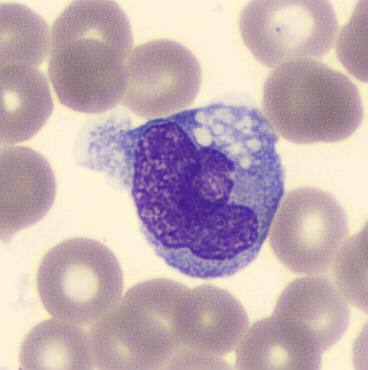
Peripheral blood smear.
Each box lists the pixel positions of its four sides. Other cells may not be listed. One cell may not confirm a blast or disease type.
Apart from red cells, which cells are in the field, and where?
Monocyte: left=123, top=99, right=287, bottom=280